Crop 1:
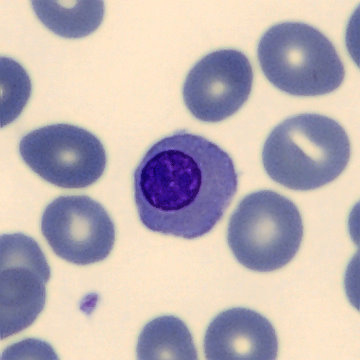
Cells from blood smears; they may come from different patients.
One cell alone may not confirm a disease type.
Erythroblast.
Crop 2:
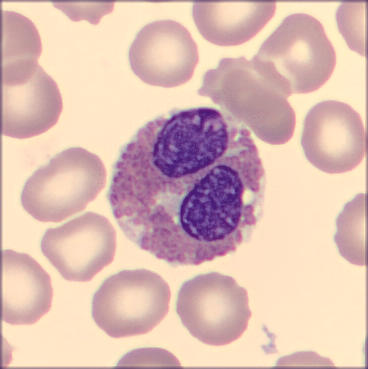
Eosinophil.
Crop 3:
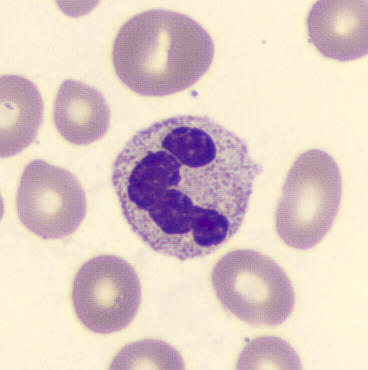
Neutrophil.
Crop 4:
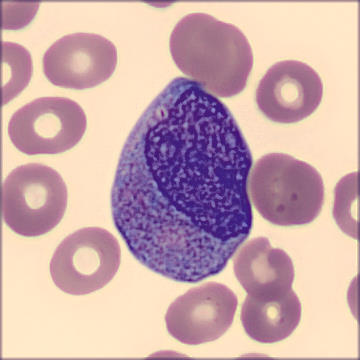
Acute promyelocytic leukemia (AML-M3) cell.
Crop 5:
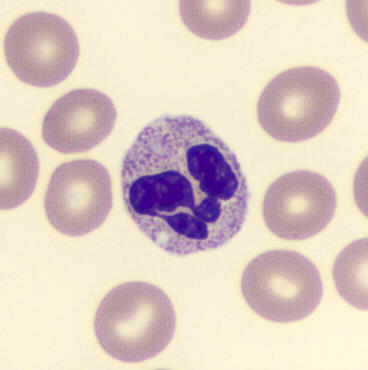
Neutrophil.
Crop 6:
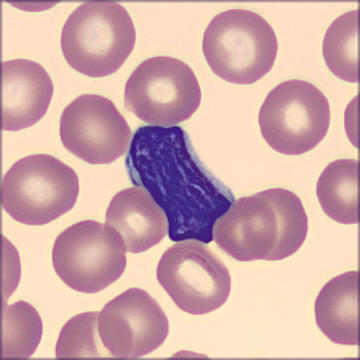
Chronic lymphocytic leukemia cell.